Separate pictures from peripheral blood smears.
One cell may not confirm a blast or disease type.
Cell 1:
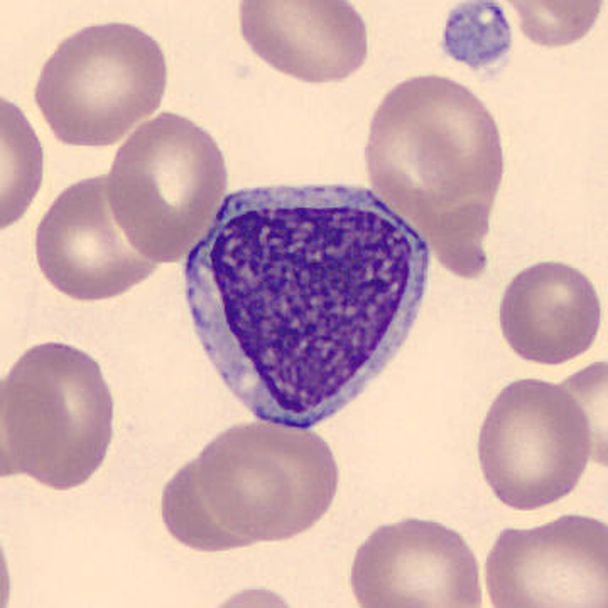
Myeloblast.
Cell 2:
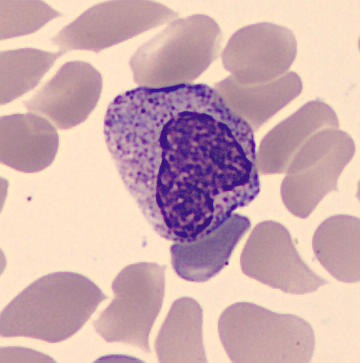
Metamyelocyte.
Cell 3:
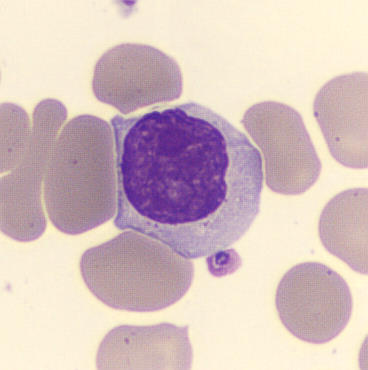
Hyperbasophilic/activated lymphocyte.
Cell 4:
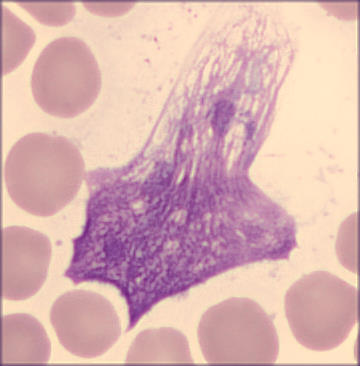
Lysed cell.
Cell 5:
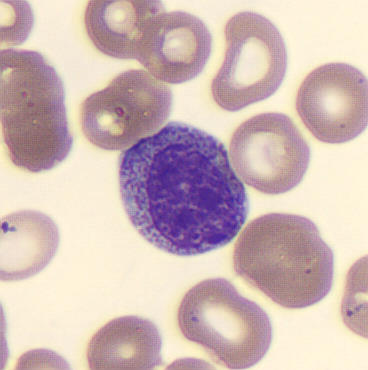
Myelocyte.
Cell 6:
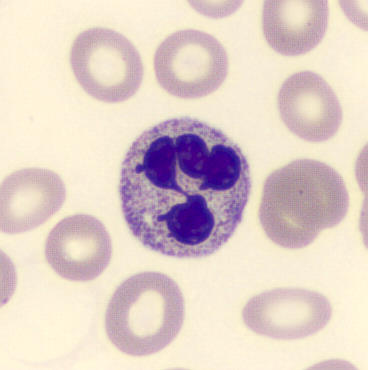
Neutrophil.
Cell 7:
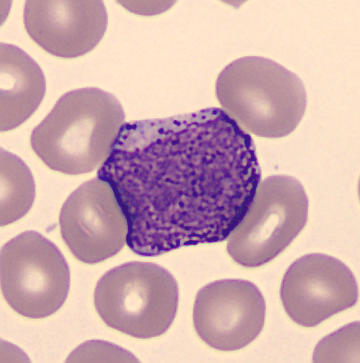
Myelocyte.
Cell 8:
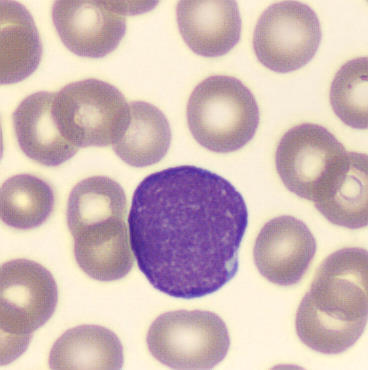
Lymphoblast.